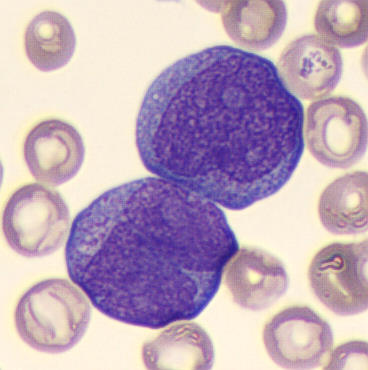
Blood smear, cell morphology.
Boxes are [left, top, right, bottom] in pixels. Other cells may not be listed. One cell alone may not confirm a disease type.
[60, 173, 240, 332]: acute promyelocytic leukemia (AML-M3) cell
[132, 42, 305, 213]: acute promyelocytic leukemia (AML-M3) cell